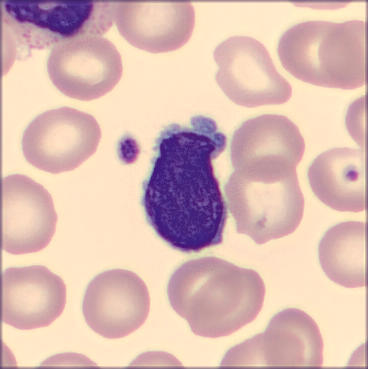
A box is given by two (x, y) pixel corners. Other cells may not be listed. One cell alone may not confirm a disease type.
Peripheral blood smear.
(139, 118)-(227, 254): Sézary cell